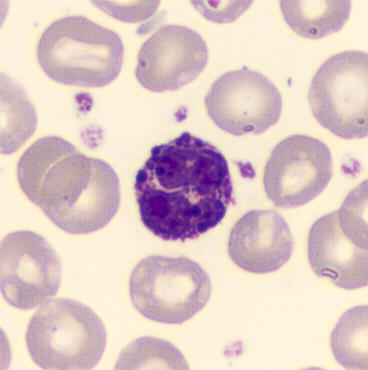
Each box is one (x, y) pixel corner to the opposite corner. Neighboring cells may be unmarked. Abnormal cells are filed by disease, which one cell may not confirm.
Blood smear, cell morphology.
(132, 129) to (237, 244): basophil